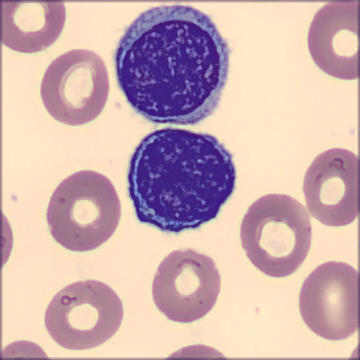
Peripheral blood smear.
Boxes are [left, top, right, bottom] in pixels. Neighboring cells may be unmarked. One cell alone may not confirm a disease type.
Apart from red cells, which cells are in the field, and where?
Lymphocyte: [113, 5, 233, 127]
Lymphocyte: [124, 131, 236, 239]